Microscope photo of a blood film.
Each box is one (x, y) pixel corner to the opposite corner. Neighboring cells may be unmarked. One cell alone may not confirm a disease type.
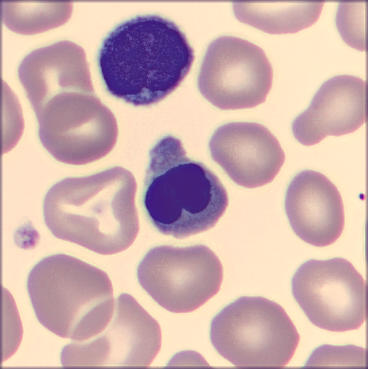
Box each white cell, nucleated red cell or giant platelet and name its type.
Lymphocyte: (88, 5) to (173, 106)
Erythroblast: (140, 135) to (226, 239)